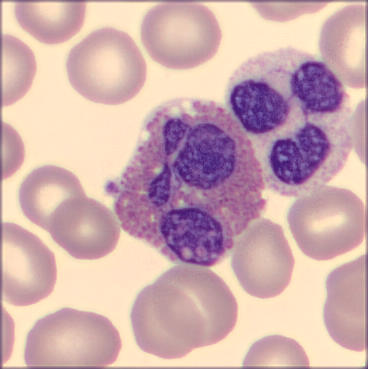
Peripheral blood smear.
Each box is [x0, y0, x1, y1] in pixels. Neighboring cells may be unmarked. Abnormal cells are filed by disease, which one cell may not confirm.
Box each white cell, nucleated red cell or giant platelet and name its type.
Eosinophil: [113, 97, 265, 268]
Neutrophil: [219, 29, 347, 188]